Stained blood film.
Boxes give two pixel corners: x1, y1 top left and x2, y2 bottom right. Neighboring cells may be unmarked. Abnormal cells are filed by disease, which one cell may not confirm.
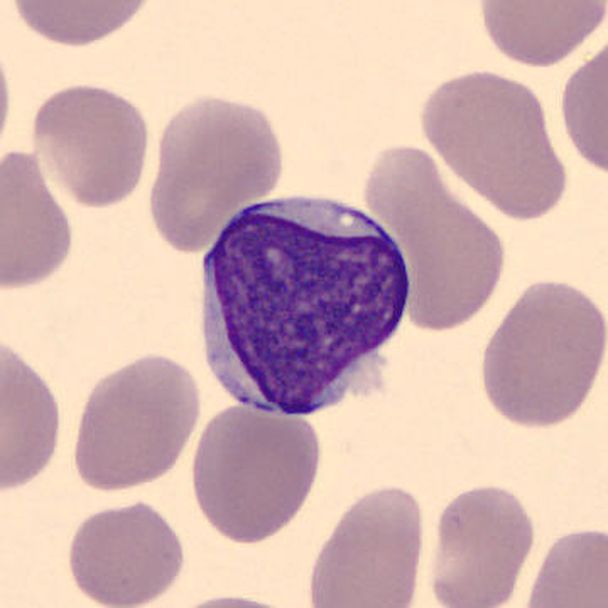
x1=198 y1=196 x2=410 y2=416: marginal zone lymphoma cell